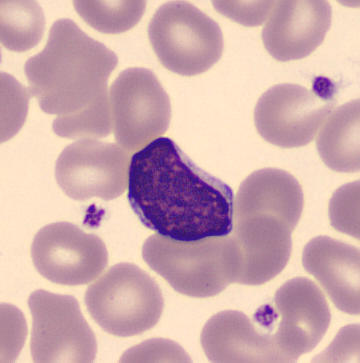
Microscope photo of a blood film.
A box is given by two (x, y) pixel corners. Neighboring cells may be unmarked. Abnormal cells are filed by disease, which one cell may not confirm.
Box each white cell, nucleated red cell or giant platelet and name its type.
Chronic lymphocytic leukemia cell: (125, 134)-(234, 241)